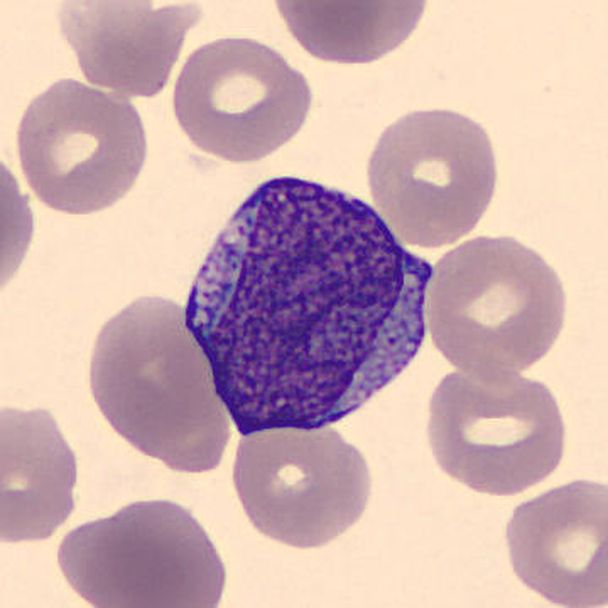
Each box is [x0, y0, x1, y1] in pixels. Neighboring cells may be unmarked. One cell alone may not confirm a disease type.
Stained blood film.
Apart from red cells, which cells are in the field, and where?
Myeloblast: [184, 174, 431, 433]